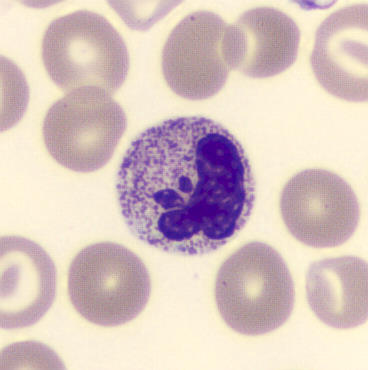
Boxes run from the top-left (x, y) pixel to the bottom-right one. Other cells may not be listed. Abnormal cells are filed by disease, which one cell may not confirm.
Microscope photo of a blood film.
Neutrophil: (114, 113) to (258, 260)